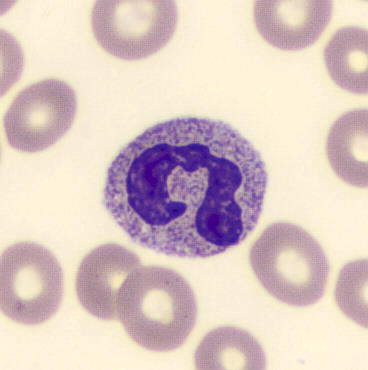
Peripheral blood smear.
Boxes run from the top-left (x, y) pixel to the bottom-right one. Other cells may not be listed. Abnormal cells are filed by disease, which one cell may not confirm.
Neutrophil: (101, 114) to (270, 262)